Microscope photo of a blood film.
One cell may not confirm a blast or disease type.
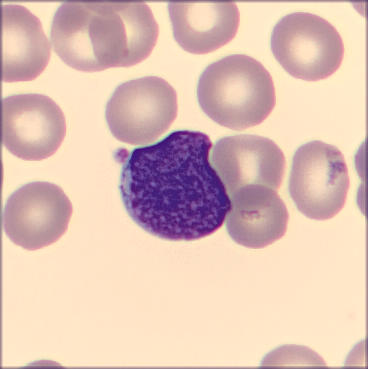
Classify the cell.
The cell is a lymphoblast.